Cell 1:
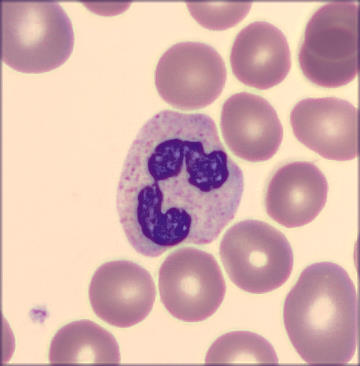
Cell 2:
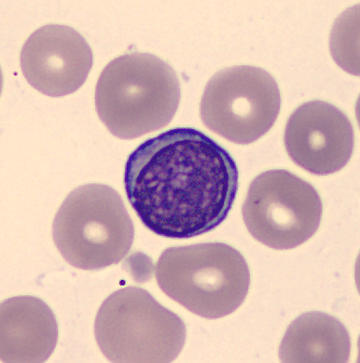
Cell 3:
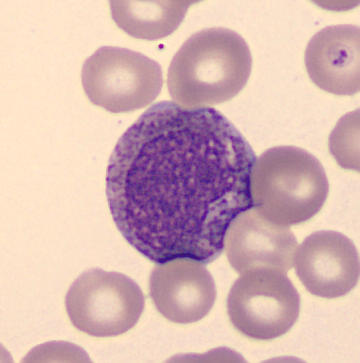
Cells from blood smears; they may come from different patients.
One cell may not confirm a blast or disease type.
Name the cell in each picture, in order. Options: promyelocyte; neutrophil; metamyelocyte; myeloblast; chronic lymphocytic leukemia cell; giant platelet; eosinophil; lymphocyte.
Cell 1: neutrophil
Cell 2: chronic lymphocytic leukemia cell
Cell 3: promyelocyte